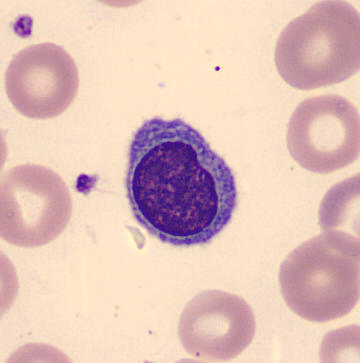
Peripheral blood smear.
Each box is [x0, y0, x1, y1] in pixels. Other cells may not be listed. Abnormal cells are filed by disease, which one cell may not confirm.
[123, 116, 238, 248]: marginal zone lymphoma cell